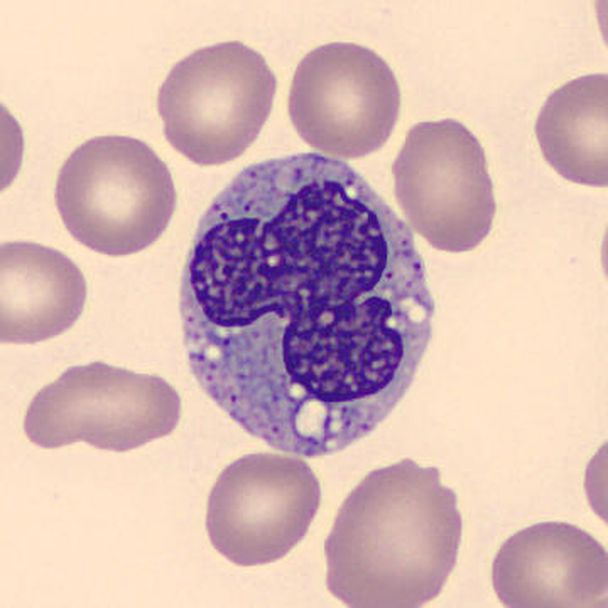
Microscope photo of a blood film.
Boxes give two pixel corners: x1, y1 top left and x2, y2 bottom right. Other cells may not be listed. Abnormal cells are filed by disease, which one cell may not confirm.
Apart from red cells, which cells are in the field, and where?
Monocyte: x1=174 y1=146 x2=439 y2=461